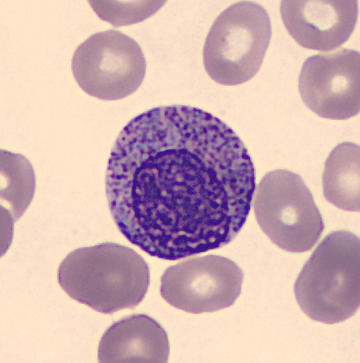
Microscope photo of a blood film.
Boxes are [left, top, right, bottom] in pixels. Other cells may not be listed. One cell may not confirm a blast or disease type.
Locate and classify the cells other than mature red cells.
Myelocyte: [101, 103, 255, 262]